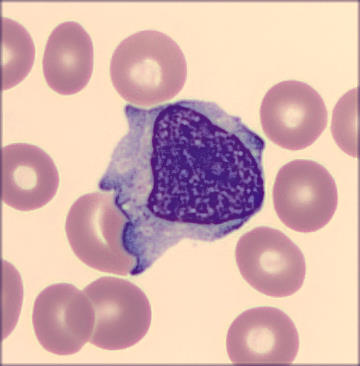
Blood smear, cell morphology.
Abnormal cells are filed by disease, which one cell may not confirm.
This is a hyperbasophilic/activated lymphocyte.